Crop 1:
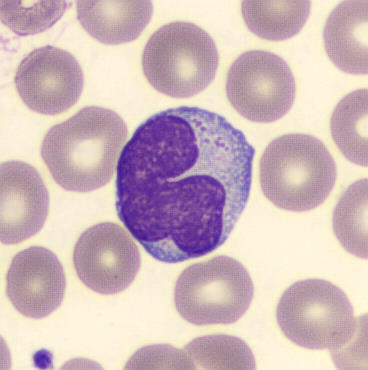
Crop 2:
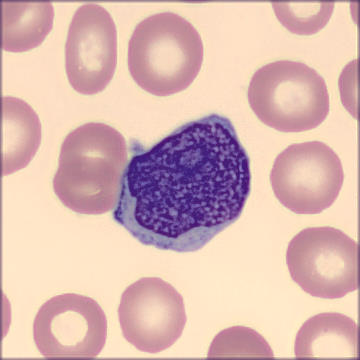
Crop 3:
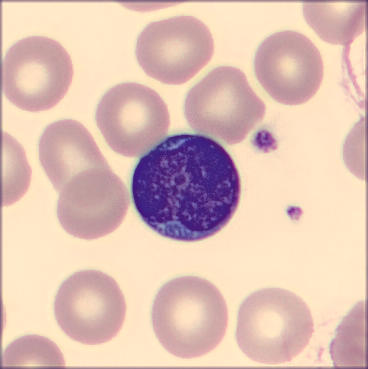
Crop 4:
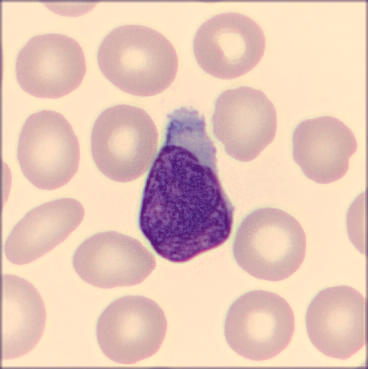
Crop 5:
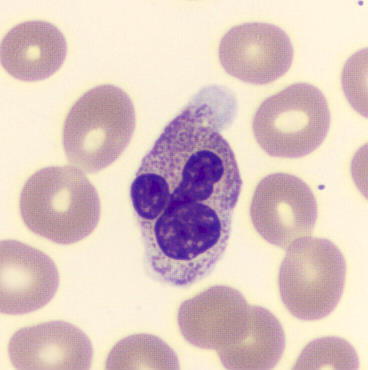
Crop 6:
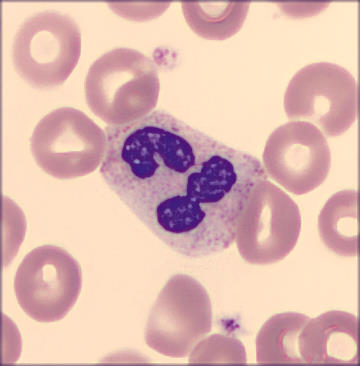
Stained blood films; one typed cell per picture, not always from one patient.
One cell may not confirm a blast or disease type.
Crop 1: hyperbasophilic/activated lymphocyte
Crop 2: undifferentiated blast
Crop 3: chronic lymphocytic leukemia cell
Crop 4: Sézary cell
Crop 5: neutrophil
Crop 6: neutrophil